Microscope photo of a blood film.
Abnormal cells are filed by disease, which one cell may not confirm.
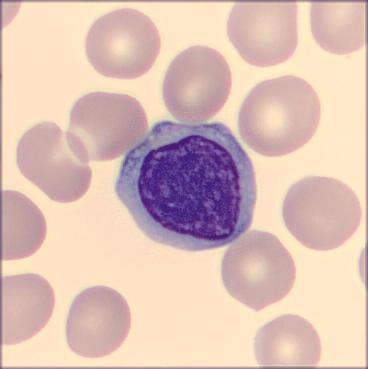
Lymphocyte.